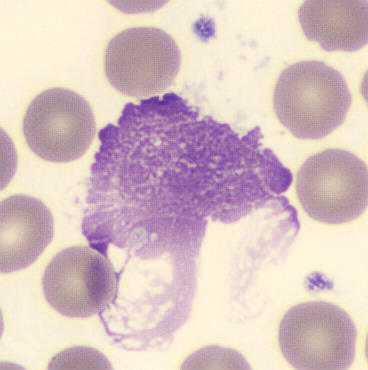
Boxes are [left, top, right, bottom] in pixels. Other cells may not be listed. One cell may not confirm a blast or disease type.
Microscope photo of a blood film.
Lysed cell: [82, 84, 293, 333]